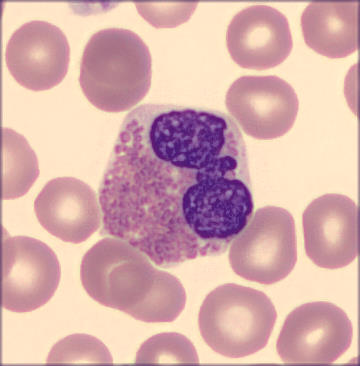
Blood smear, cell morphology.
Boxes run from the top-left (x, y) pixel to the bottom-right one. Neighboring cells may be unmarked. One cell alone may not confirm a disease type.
Lysed cell: (57, 2) to (141, 15)
Eosinophil: (97, 101) to (253, 268)